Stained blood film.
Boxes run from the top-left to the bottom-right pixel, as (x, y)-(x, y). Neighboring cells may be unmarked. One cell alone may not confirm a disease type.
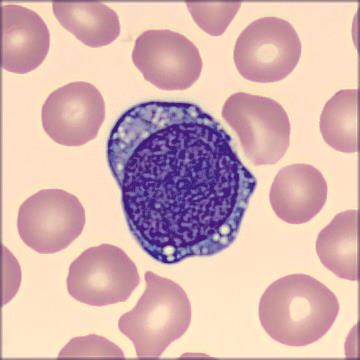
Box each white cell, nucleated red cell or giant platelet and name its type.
Lymphoblast: (105, 99)-(256, 265)